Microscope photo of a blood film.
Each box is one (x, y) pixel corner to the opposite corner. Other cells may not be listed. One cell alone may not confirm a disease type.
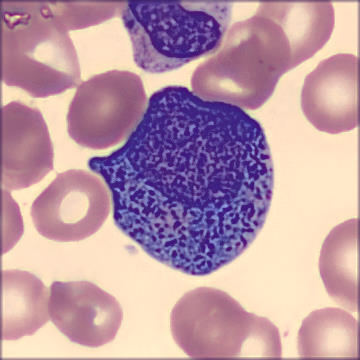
(95, 84) to (277, 279): promyelocyte